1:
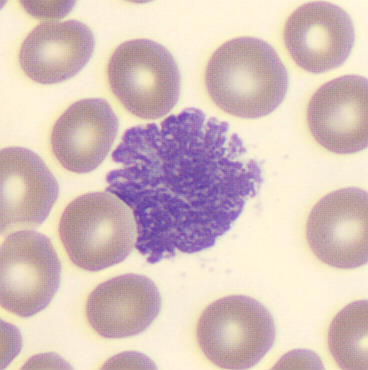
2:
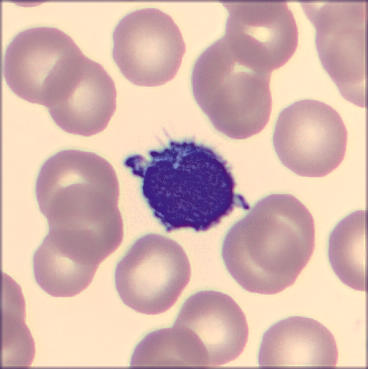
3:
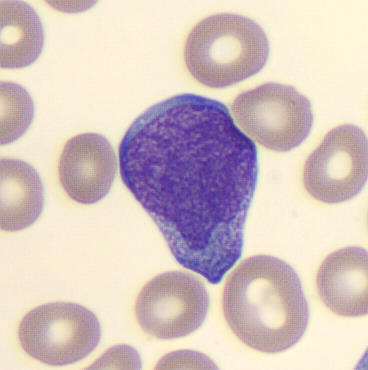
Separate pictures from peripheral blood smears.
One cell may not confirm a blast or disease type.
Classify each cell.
1: lysed cell
2: lymphocyte
3: myeloblast